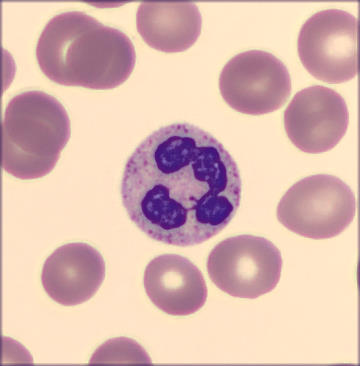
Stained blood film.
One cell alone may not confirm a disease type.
Neutrophil.